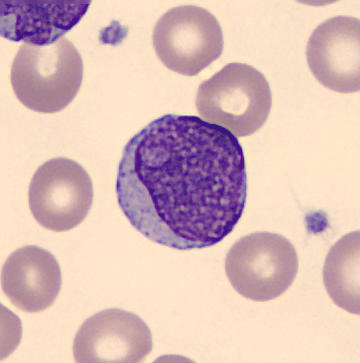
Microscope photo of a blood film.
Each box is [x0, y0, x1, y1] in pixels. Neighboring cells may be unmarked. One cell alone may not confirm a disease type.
[113, 112, 250, 253]: myeloblast